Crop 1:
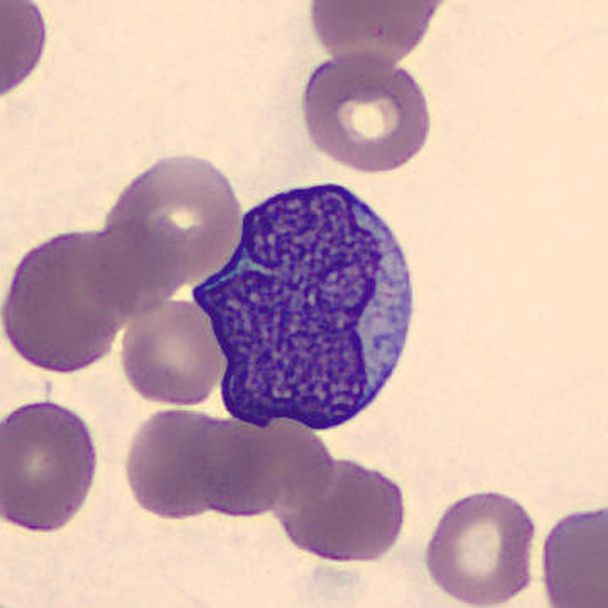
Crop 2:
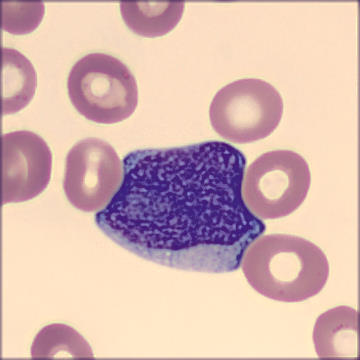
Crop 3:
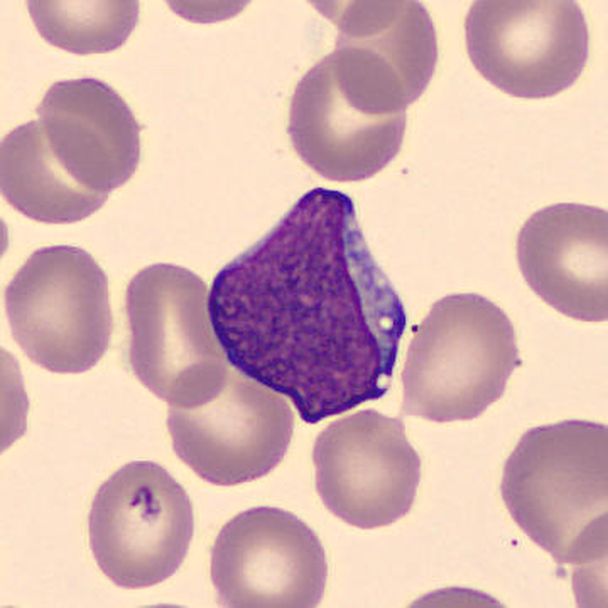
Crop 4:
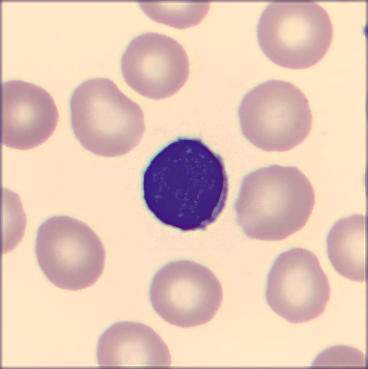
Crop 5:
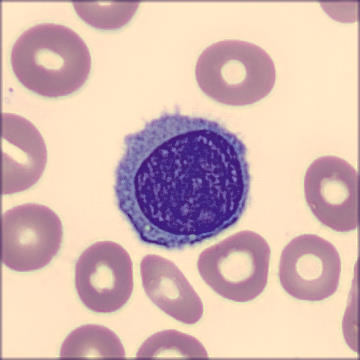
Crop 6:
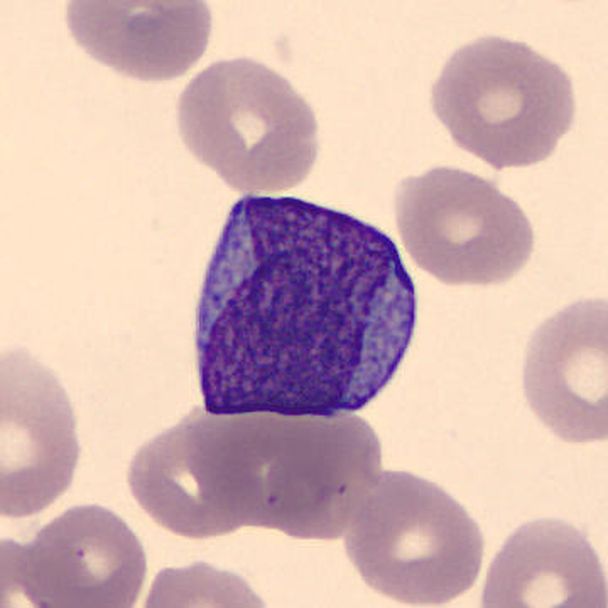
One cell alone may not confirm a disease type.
Separate pictures from peripheral blood smears.
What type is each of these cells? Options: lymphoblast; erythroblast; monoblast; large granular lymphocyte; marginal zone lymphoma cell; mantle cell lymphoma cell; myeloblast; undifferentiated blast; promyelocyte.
Crop 1: myeloblast
Crop 2: undifferentiated blast
Crop 3: undifferentiated blast
Crop 4: lymphoblast
Crop 5: mantle cell lymphoma cell
Crop 6: myeloblast